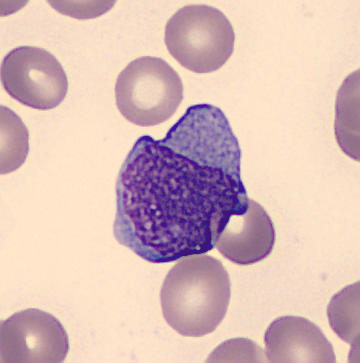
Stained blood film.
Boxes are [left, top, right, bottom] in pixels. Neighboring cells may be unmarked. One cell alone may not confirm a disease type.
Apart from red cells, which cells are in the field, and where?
Myeloblast: [110, 104, 248, 264]